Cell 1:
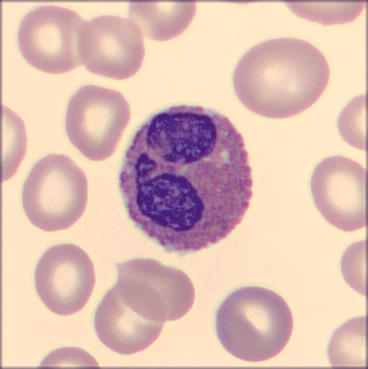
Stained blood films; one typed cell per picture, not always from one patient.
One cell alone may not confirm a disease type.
Eosinophil.
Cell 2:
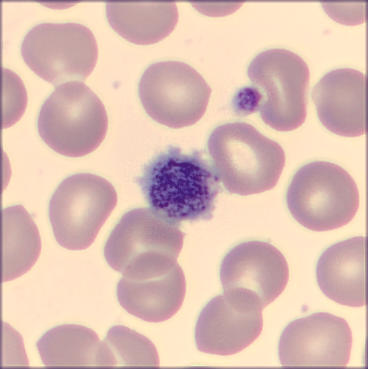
Giant platelet.
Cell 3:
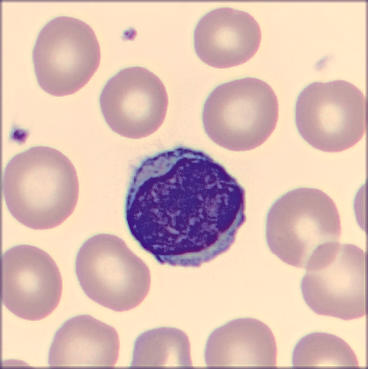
Chronic lymphocytic leukemia cell.
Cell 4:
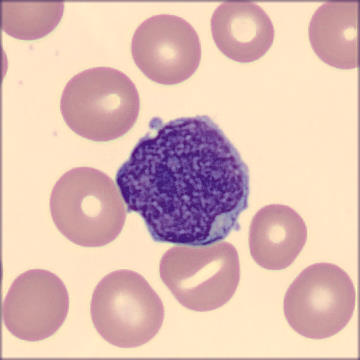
Undifferentiated blast.